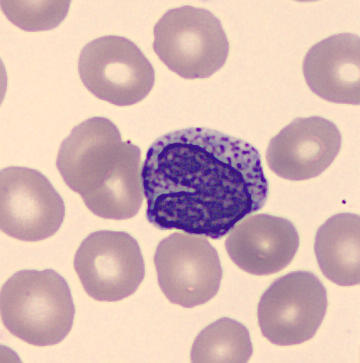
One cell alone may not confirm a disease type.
Stained blood film.
Cell type: metamyelocyte.